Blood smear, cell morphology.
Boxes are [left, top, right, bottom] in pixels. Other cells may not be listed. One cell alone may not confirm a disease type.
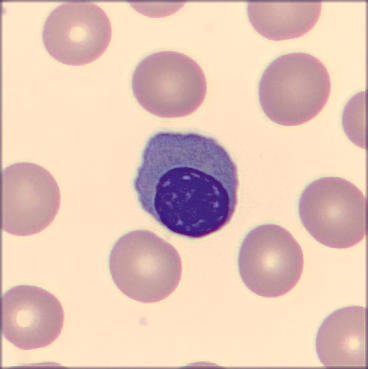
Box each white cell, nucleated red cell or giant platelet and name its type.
Erythroblast: [132, 126, 239, 239]